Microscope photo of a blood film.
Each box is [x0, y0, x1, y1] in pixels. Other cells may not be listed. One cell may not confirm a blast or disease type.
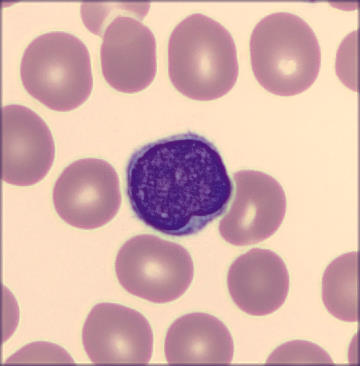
Lymphocyte: [123, 131, 232, 237]